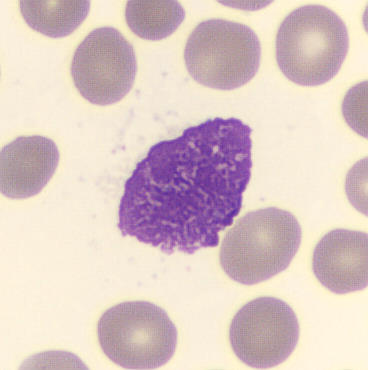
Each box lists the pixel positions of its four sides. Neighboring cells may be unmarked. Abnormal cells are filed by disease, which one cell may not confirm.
Peripheral blood smear.
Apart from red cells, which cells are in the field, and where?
Lysed cell: left=115, top=116, right=256, bottom=258